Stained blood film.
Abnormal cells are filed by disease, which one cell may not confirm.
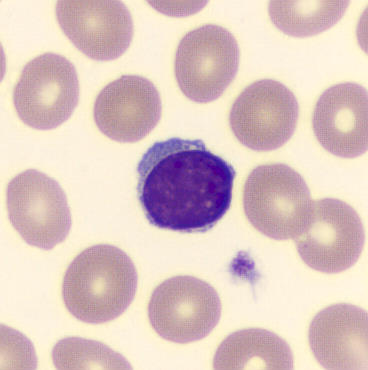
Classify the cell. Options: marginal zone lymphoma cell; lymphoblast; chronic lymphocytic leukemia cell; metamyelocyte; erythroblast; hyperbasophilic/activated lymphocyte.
This is a chronic lymphocytic leukemia cell.